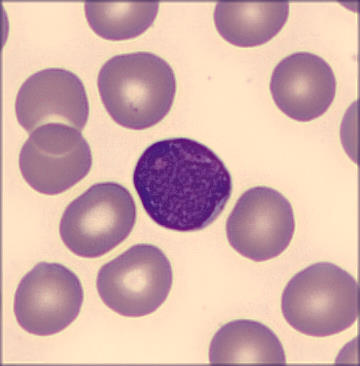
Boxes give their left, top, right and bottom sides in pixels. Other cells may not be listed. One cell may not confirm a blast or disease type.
Peripheral blood smear.
Follicular lymphoma cell: left=131, top=135, right=232, bottom=232